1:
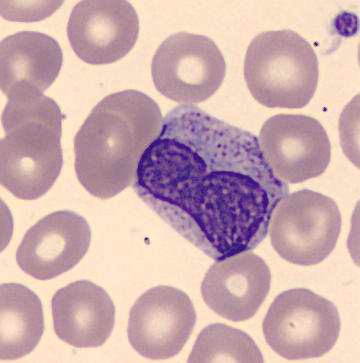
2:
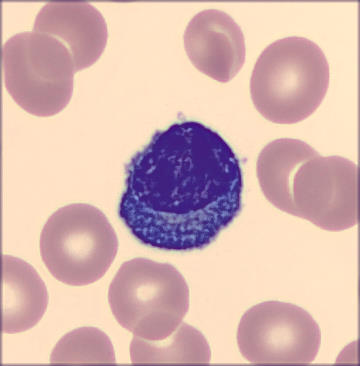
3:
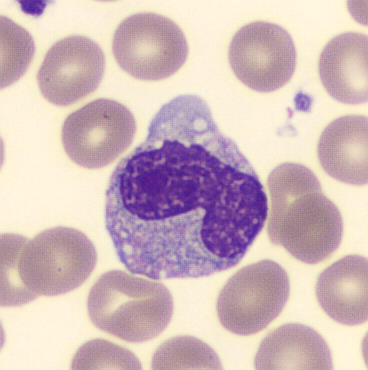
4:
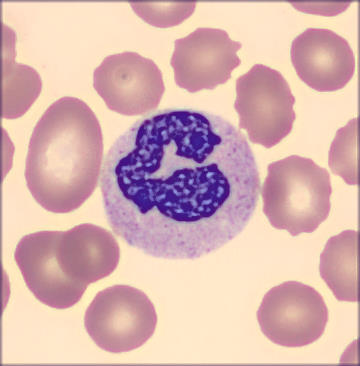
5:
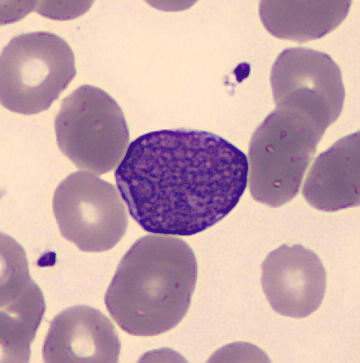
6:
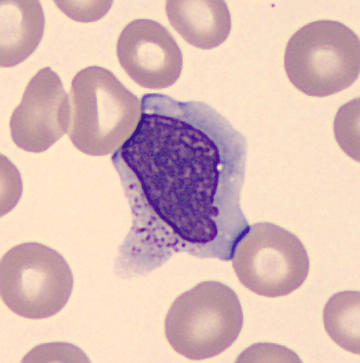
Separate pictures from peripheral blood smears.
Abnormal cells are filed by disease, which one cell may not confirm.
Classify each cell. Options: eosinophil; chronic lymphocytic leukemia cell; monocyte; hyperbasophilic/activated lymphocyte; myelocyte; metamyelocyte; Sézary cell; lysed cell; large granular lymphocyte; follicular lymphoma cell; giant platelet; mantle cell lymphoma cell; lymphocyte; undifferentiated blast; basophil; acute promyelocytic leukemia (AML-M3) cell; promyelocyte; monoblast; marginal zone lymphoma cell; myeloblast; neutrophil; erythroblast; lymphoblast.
1: metamyelocyte
2: hyperbasophilic/activated lymphocyte
3: monocyte
4: neutrophil
5: undifferentiated blast
6: large granular lymphocyte